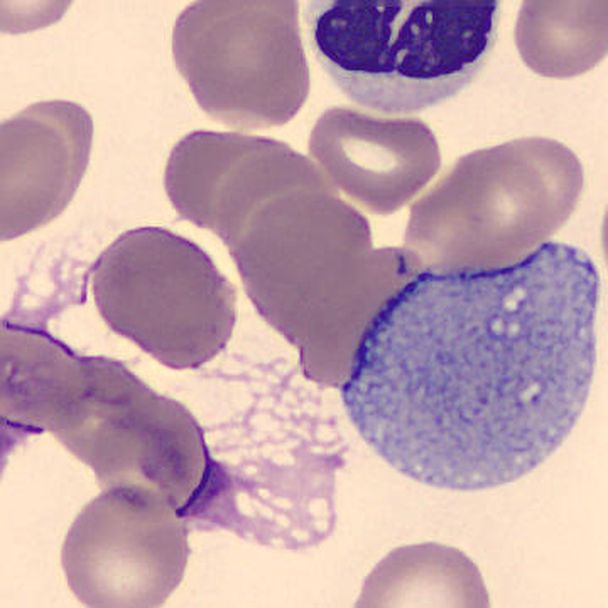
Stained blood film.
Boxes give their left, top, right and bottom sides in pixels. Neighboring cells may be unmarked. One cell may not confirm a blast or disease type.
Lymphocyte: left=305, top=0, right=502, bottom=117
Giant platelet: left=337, top=241, right=607, bottom=495